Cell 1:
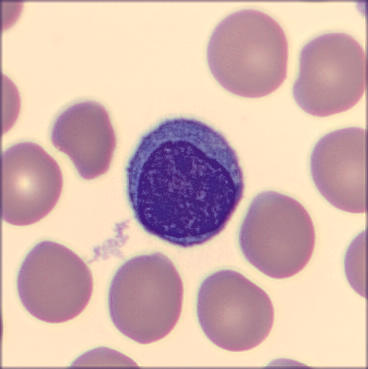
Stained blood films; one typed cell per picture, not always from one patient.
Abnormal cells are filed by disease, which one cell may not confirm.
Lymphocyte.
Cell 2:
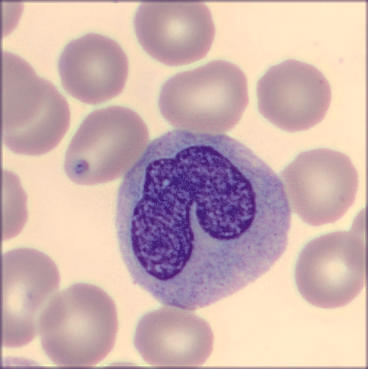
Monocyte.